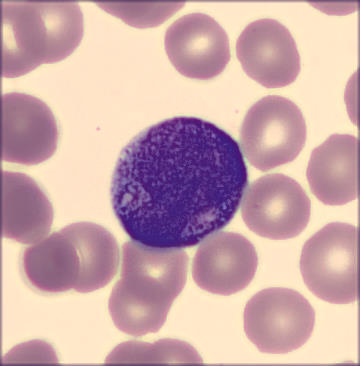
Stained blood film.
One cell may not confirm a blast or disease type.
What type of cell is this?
Acute promyelocytic leukemia (AML-M3) cell.